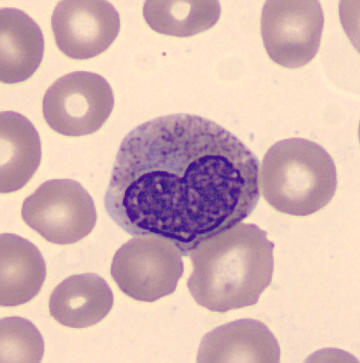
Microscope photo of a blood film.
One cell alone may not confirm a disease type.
Cell type: metamyelocyte.